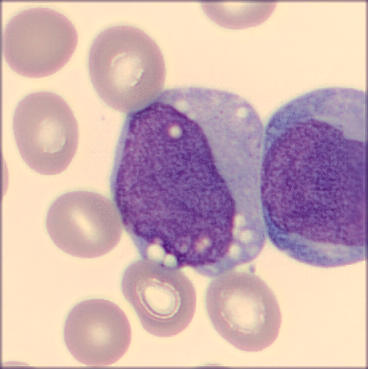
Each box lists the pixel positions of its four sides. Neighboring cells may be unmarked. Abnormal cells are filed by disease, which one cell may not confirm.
Blood smear, cell morphology.
left=107, top=85, right=264, bottom=278: monoblast
left=255, top=61, right=349, bottom=288: monoblast